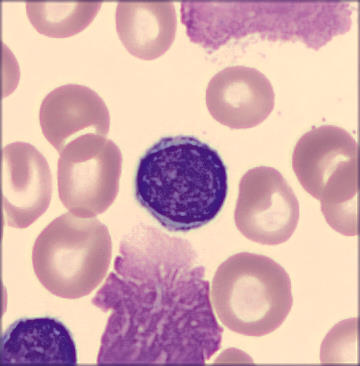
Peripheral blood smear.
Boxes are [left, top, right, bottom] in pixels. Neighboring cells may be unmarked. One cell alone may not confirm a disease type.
Lysed cell: [100, 240, 240, 358]
Chronic lymphocytic leukemia cell: [132, 132, 228, 232]
Lysed cell: [171, 0, 360, 70]
3 cells are marked: lysed cell (2) and chronic lymphocytic leukemia cell (1).